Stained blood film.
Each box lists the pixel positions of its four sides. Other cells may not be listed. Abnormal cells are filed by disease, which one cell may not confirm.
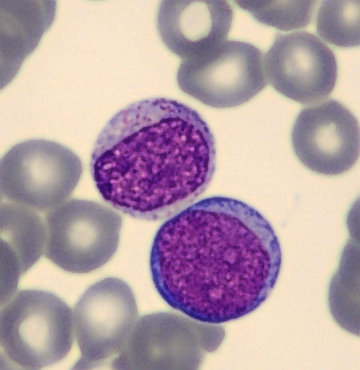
left=88, top=95, right=218, bottom=222: myelocyte
left=148, top=194, right=283, bottom=324: myeloblast